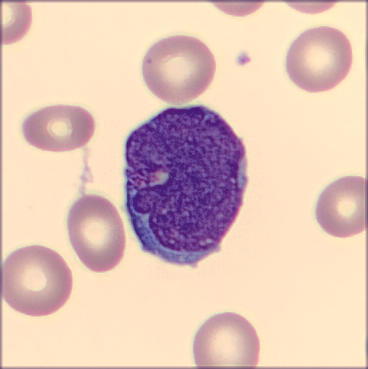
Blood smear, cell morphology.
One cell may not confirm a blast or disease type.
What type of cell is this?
This is a lymphoblast.